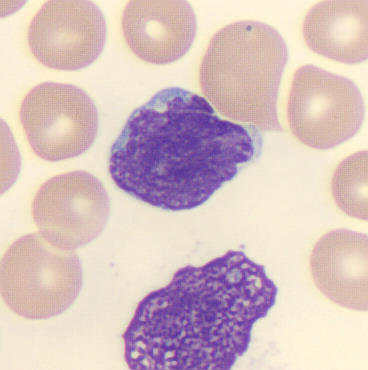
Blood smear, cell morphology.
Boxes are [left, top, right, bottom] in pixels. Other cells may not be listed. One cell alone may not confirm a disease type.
Lymphoblast: [103, 83, 261, 214]
Lysed cell: [103, 249, 316, 370]